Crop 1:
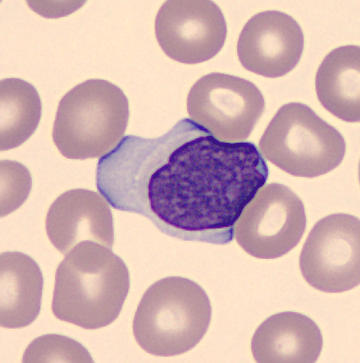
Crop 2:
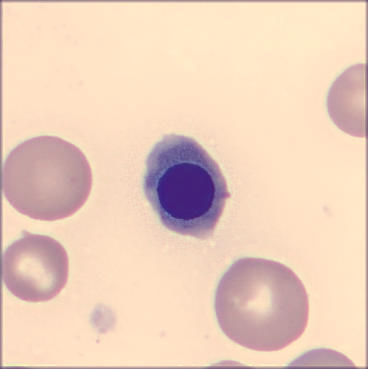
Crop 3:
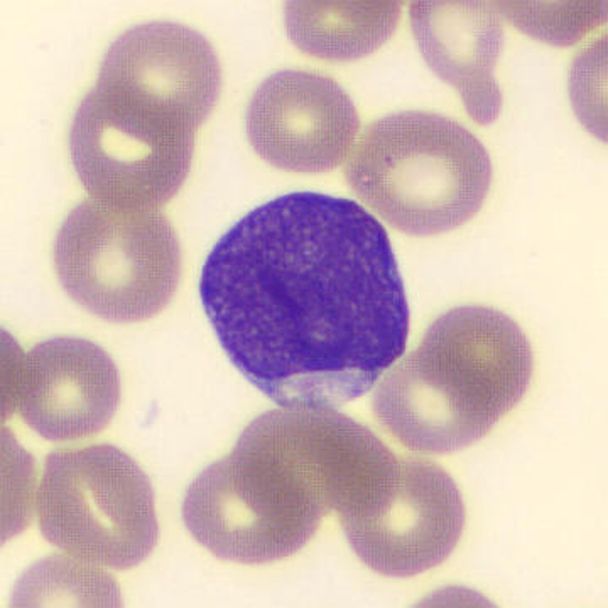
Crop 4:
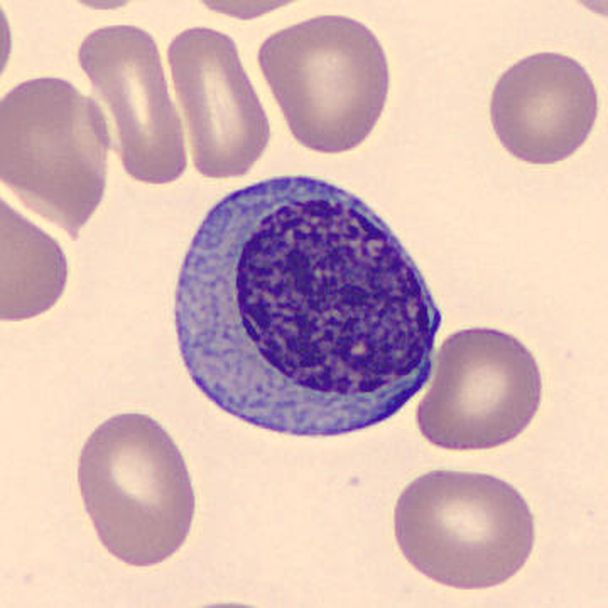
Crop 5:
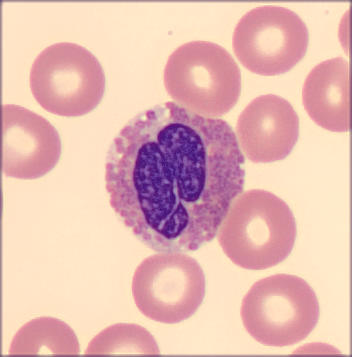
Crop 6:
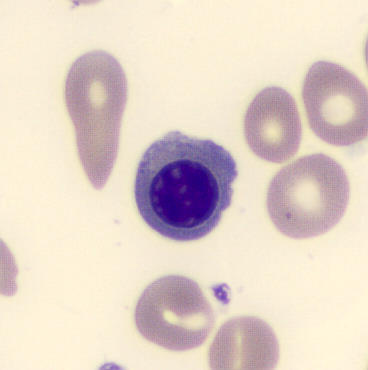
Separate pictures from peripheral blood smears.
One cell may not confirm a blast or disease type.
Crop 1: hyperbasophilic/activated lymphocyte
Crop 2: erythroblast
Crop 3: undifferentiated blast
Crop 4: monoblast
Crop 5: eosinophil
Crop 6: erythroblast